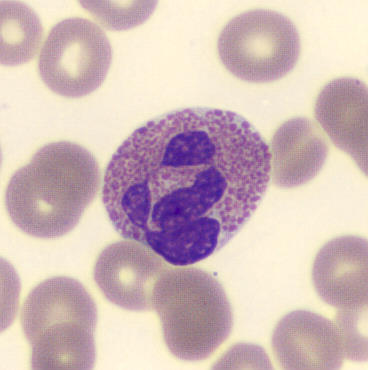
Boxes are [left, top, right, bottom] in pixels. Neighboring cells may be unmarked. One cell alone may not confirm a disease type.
Microscope photo of a blood film.
[100, 103, 273, 268]: eosinophil